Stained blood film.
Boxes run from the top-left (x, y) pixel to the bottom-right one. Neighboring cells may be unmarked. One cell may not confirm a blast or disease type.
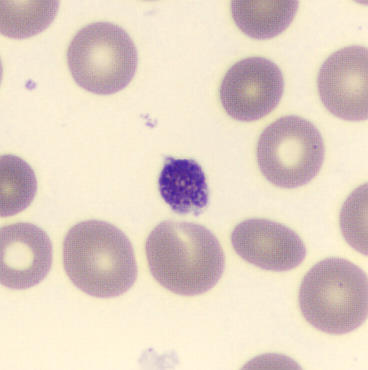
(154, 155) to (212, 217): giant platelet